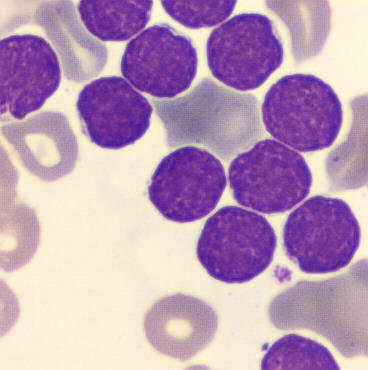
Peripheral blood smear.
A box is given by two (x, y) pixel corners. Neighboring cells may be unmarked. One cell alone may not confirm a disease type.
6 cells are marked: follicular lymphoma cell (6).
(71, 56)-(144, 155): follicular lymphoma cell
(110, 10)-(195, 92): follicular lymphoma cell
(145, 144)-(227, 223): follicular lymphoma cell
(178, 206)-(285, 274): follicular lymphoma cell
(251, 75)-(341, 152): follicular lymphoma cell
(282, 177)-(352, 279): follicular lymphoma cell